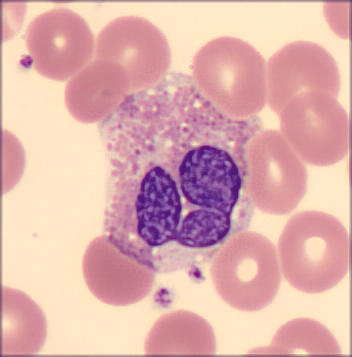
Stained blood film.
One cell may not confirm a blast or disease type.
The cell is an eosinophil.